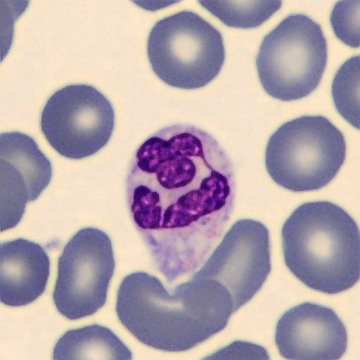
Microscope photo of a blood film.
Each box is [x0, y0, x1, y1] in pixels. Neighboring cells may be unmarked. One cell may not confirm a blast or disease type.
Neutrophil: [122, 121, 239, 281]